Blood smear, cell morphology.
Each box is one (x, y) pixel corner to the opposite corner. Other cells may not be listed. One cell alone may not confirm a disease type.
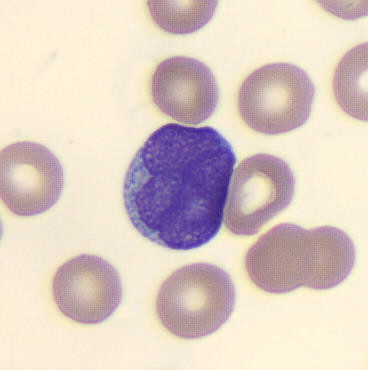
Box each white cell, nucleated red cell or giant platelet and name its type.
Undifferentiated blast: (118, 119) to (239, 252)